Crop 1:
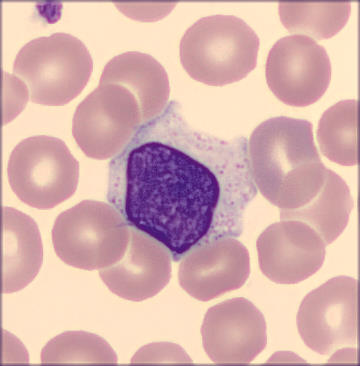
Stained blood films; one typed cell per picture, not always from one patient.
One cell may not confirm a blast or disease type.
Large granular lymphocyte.
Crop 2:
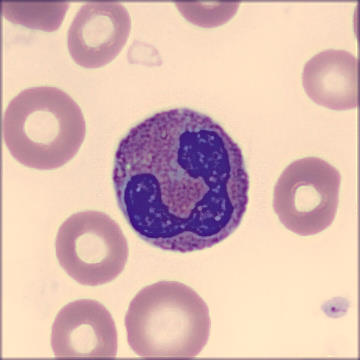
Eosinophil.
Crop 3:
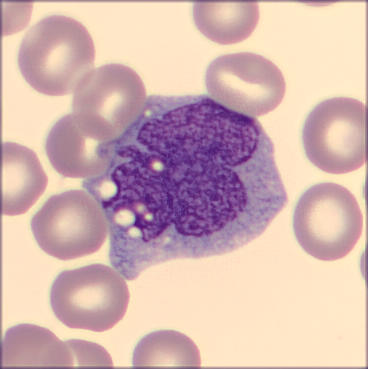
Monocyte.
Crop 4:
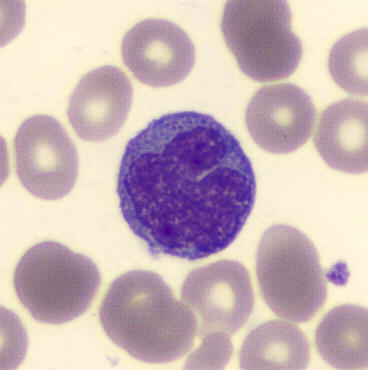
Monocyte.